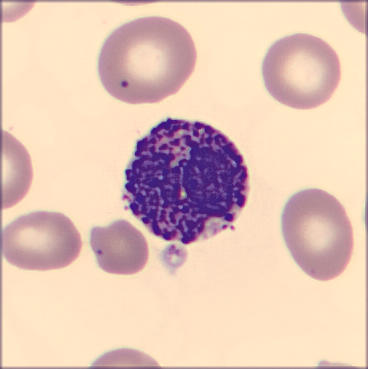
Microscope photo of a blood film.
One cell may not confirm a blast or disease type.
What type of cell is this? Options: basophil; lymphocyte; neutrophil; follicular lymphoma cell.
Basophil.